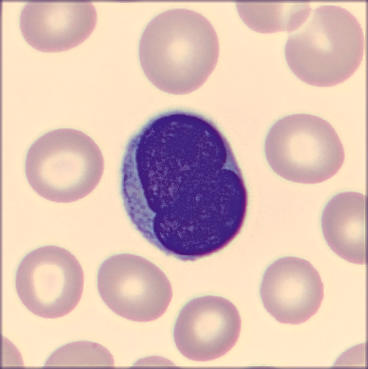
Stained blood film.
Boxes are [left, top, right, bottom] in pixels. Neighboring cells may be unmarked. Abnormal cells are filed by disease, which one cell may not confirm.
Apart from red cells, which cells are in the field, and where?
Sézary cell: [117, 104, 248, 261]